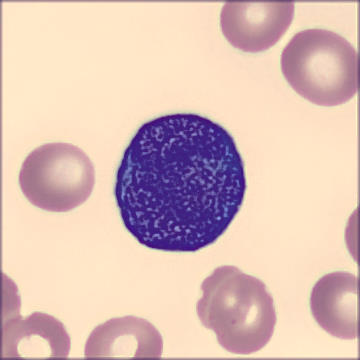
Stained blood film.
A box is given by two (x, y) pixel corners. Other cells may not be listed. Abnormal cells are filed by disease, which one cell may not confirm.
Undifferentiated blast: (111, 111)-(248, 255)